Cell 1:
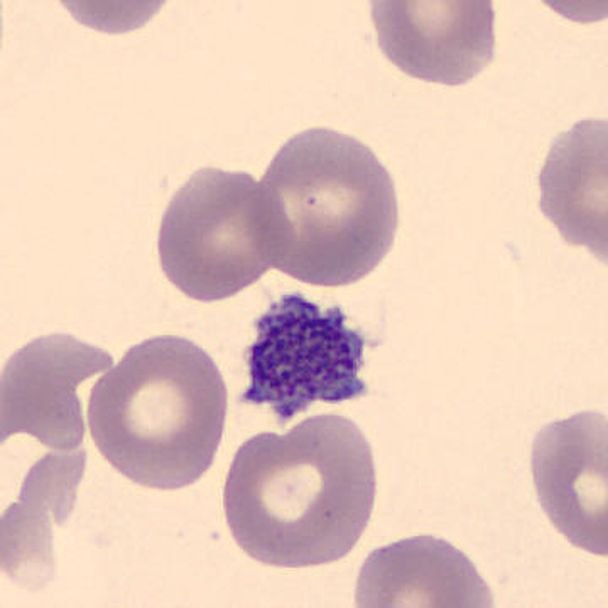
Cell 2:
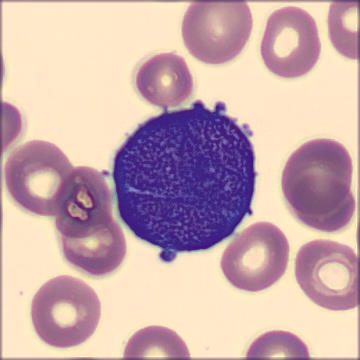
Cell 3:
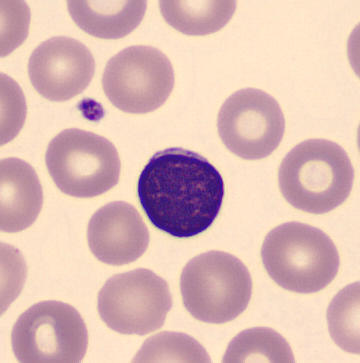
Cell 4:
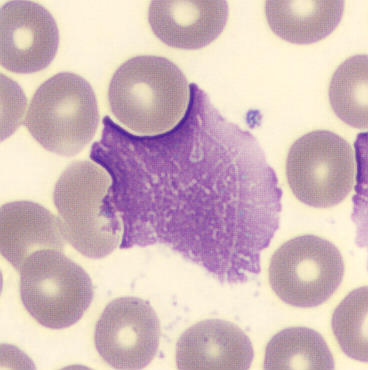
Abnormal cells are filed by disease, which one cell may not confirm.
Cells from blood smears; they may come from different patients.
Cell 1: giant platelet
Cell 2: acute promyelocytic leukemia (AML-M3) cell
Cell 3: chronic lymphocytic leukemia cell
Cell 4: lysed cell